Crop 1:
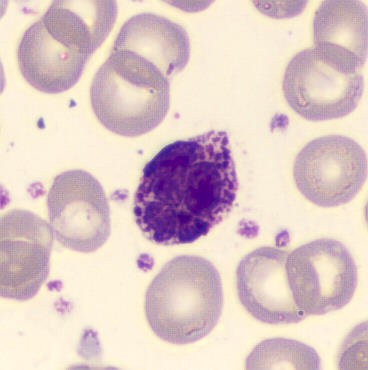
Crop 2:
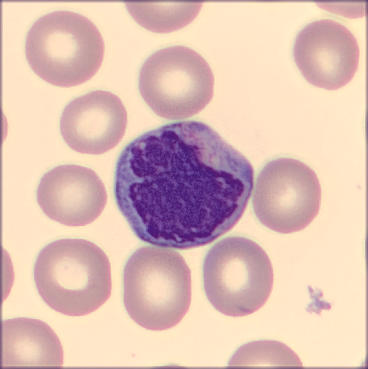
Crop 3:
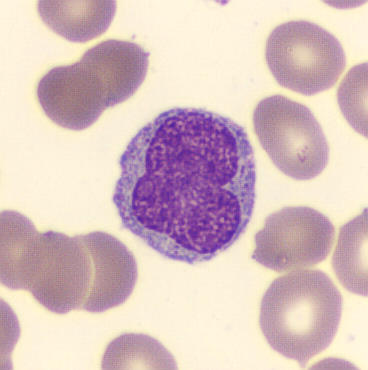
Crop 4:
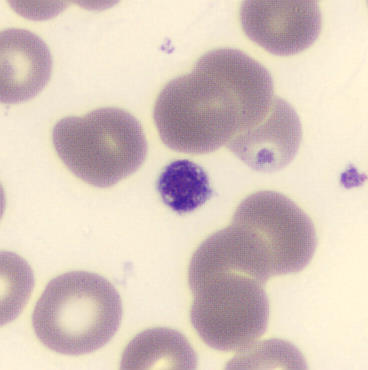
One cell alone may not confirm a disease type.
Cells from blood smears; they may come from different patients.
Crop 1: basophil
Crop 2: lymphoblast
Crop 3: monocyte
Crop 4: giant platelet